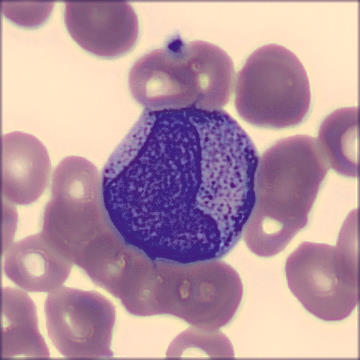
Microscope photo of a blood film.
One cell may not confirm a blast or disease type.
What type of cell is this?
The cell is an acute promyelocytic leukemia (AML-M3) cell.